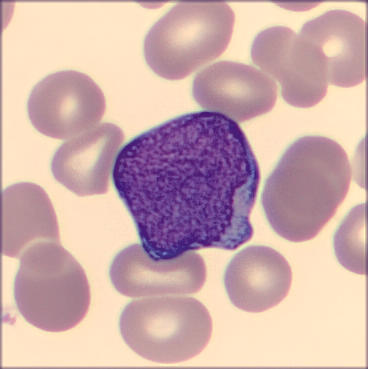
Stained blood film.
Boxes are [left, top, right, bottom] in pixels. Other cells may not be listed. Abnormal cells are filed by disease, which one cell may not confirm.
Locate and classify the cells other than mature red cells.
Undifferentiated blast: [111, 110, 261, 263]